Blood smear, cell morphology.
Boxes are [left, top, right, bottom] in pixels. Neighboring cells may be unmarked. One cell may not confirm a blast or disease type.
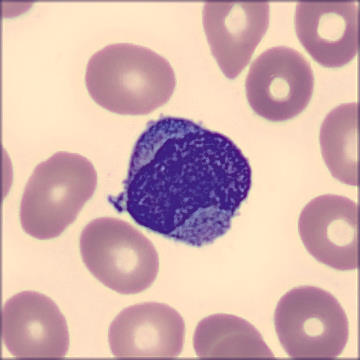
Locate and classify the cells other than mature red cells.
Acute promyelocytic leukemia (AML-M3) cell: [121, 113, 254, 249]